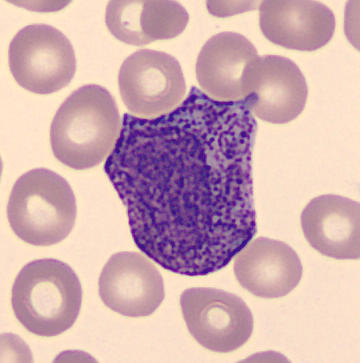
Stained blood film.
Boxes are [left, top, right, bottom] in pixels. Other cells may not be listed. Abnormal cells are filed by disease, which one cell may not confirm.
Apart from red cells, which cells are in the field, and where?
Promyelocyte: [104, 86, 257, 278]